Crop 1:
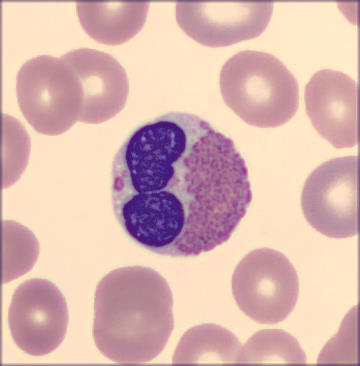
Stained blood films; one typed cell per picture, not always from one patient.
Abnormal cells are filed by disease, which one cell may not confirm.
Eosinophil.
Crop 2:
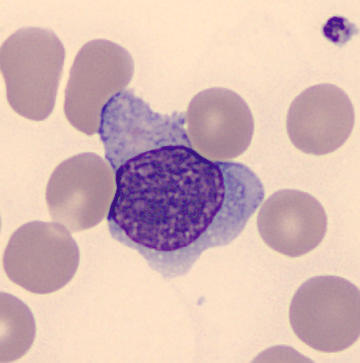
Hyperbasophilic/activated lymphocyte.
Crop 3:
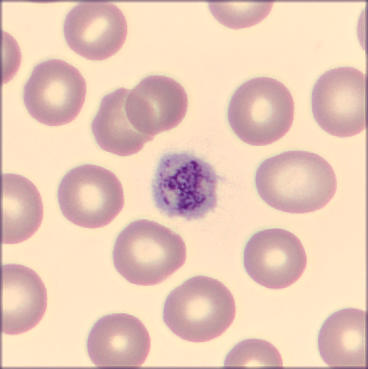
Giant platelet.
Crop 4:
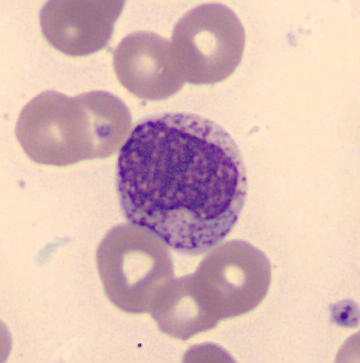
Myelocyte.
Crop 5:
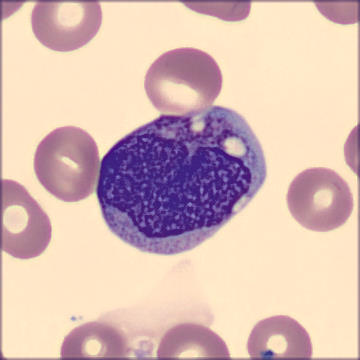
Acute promyelocytic leukemia (AML-M3) cell.
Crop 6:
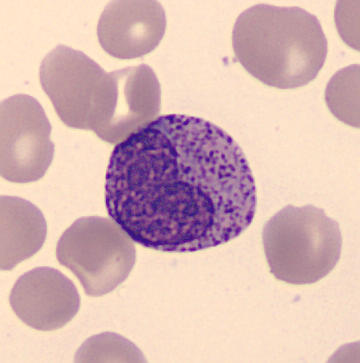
Metamyelocyte.